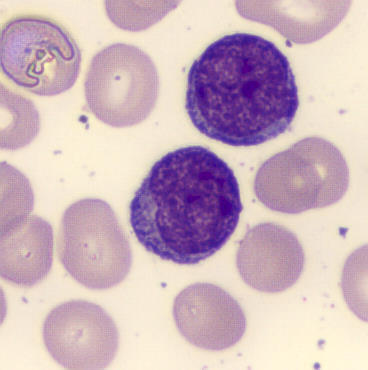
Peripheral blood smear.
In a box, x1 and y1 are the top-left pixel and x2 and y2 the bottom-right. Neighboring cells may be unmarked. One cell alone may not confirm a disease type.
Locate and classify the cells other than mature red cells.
Lymphoblast: x1=127 y1=143 x2=243 y2=267
Lymphoblast: x1=182 y1=29 x2=300 y2=148